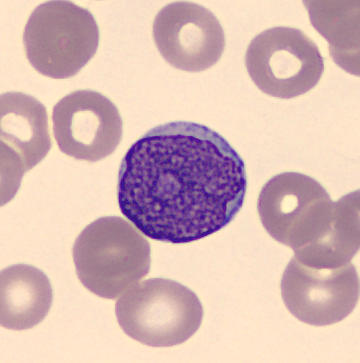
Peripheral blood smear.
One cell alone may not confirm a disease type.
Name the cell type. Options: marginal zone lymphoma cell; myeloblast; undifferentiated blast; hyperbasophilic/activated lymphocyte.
This is a myeloblast.